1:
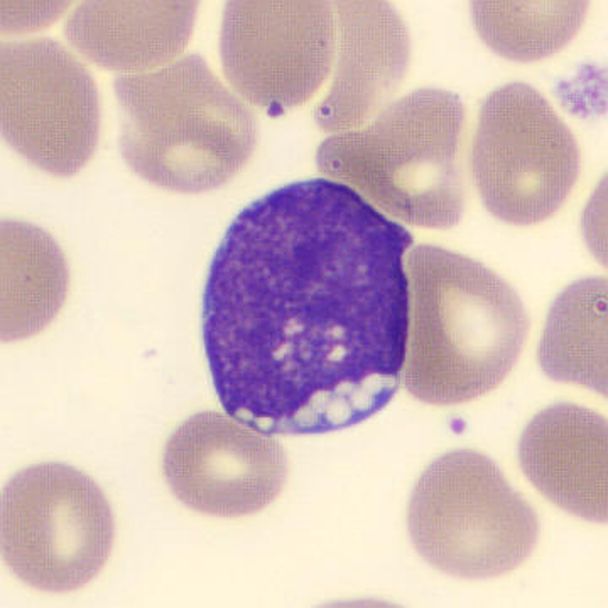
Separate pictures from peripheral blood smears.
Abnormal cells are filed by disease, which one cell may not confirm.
Undifferentiated blast.
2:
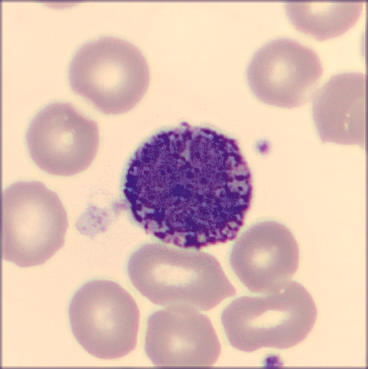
Basophil.
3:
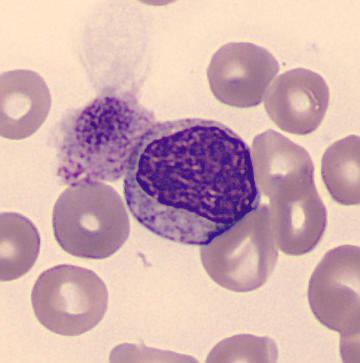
Myelocyte.
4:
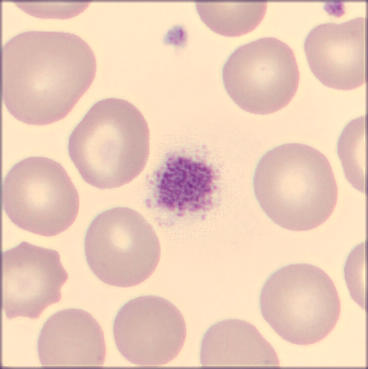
Giant platelet.
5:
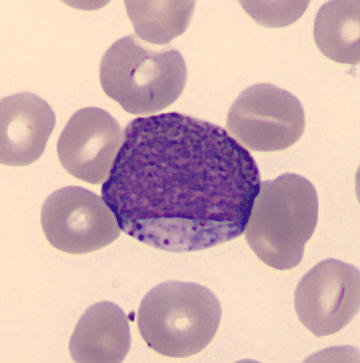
Myelocyte.
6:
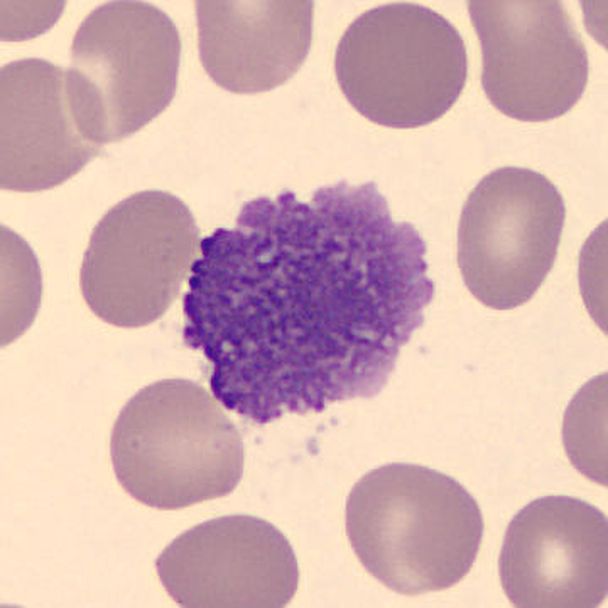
Lysed cell.
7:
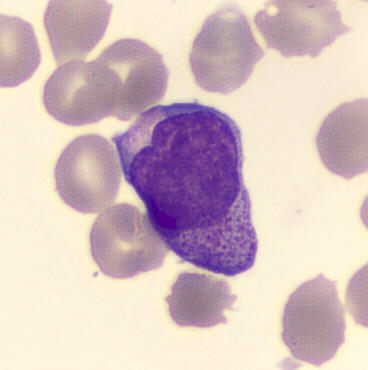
Acute promyelocytic leukemia (AML-M3) cell.
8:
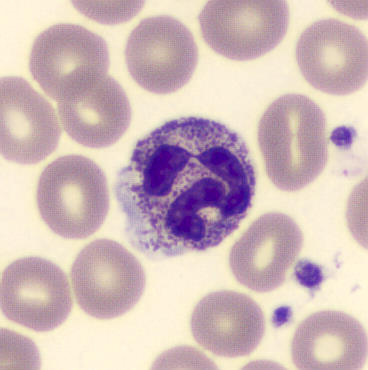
Neutrophil.